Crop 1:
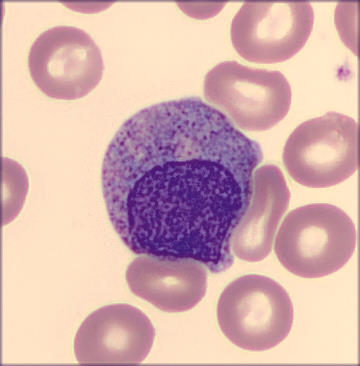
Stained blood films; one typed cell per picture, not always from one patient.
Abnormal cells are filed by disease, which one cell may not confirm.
Myelocyte.
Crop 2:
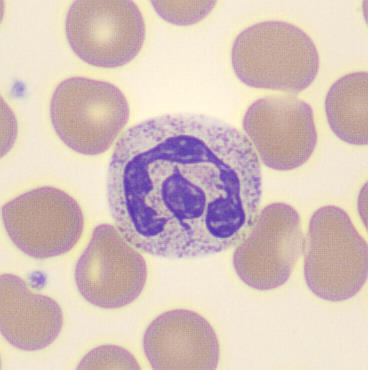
Neutrophil.
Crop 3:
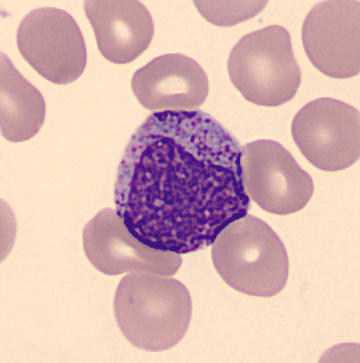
Myelocyte.
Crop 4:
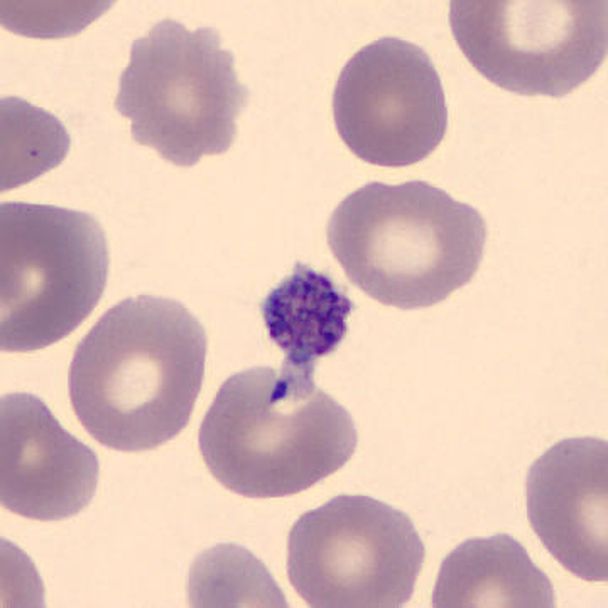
Giant platelet.